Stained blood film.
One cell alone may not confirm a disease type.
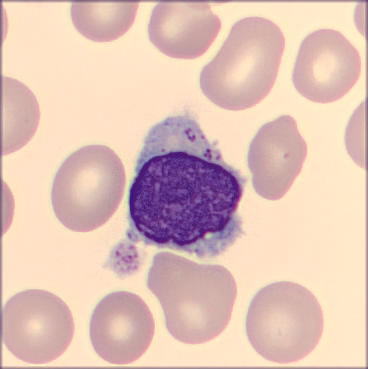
The cell is a large granular lymphocyte.